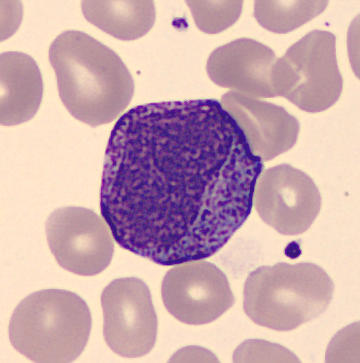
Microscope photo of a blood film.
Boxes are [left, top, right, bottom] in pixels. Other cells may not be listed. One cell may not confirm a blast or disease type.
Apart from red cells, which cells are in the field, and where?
Promyelocyte: [96, 97, 261, 267]